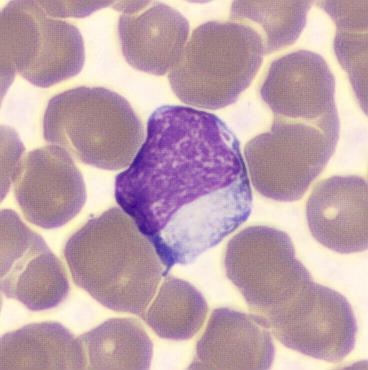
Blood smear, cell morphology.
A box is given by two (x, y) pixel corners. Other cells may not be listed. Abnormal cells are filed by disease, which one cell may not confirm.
(113, 104)-(255, 267): hyperbasophilic/activated lymphocyte